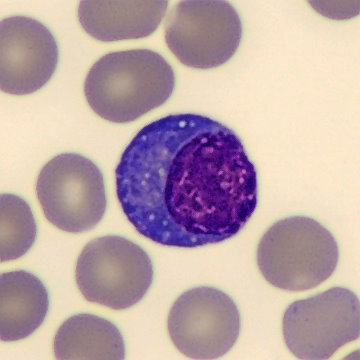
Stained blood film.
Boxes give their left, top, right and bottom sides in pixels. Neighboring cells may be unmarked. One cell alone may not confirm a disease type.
Hyperbasophilic/activated lymphocyte: left=111, top=110, right=263, bottom=252